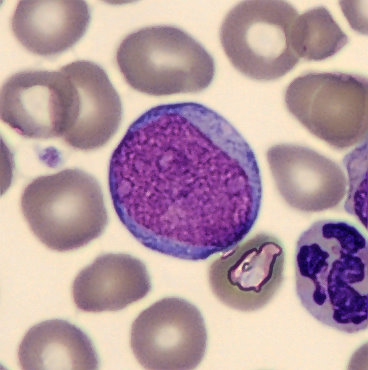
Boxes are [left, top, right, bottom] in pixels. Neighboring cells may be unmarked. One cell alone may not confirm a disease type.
Stained blood film.
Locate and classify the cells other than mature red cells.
Undifferentiated blast: [105, 100, 265, 260]
Neutrophil: [291, 216, 368, 335]